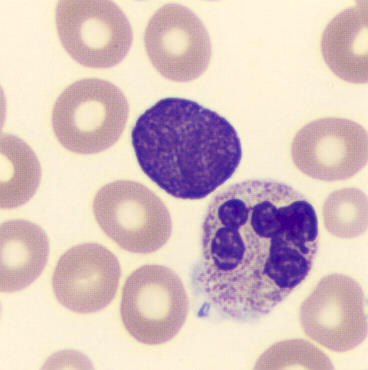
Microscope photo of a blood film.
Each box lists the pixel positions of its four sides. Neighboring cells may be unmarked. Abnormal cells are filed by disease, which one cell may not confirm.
Mantle cell lymphoma cell: left=129, top=95, right=243, bottom=201
Neutrophil: left=191, top=176, right=320, bottom=323